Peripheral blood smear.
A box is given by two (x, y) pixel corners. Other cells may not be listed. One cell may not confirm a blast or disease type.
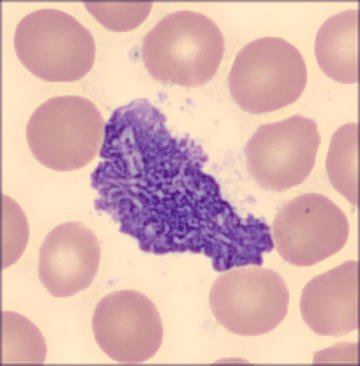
(87, 99)-(262, 272): lysed cell